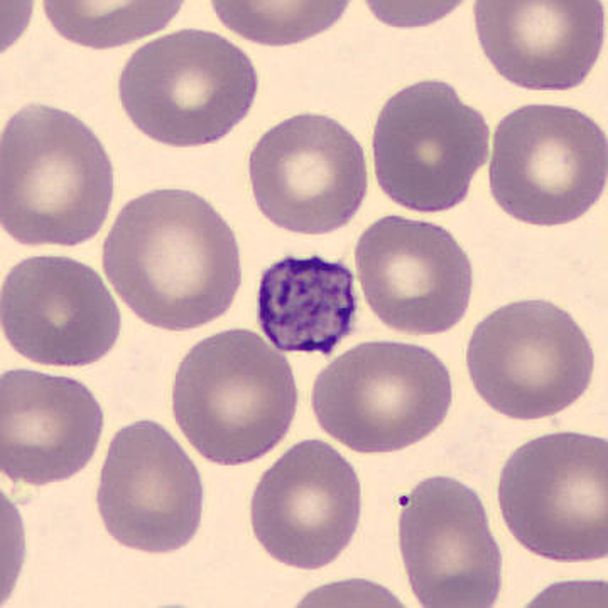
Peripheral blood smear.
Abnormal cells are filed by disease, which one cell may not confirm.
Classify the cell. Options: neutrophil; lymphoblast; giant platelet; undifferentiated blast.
Giant platelet.